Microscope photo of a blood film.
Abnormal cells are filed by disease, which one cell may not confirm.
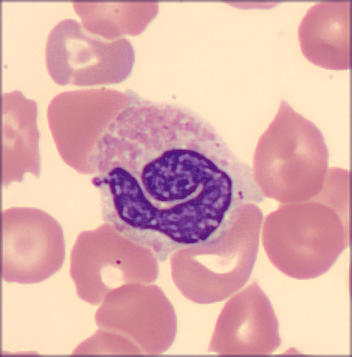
This is an eosinophil.